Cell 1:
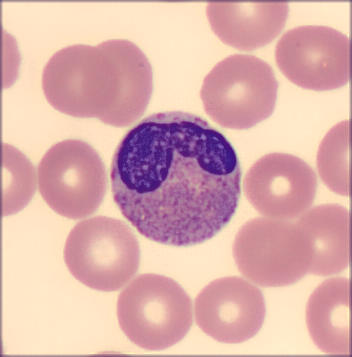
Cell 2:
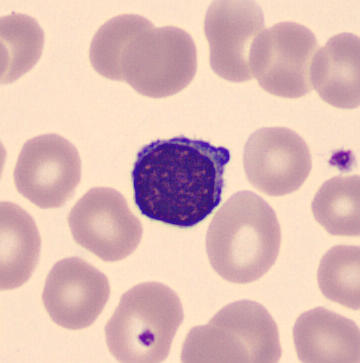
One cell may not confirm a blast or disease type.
Cells from blood smears; they may come from different patients.
Cell 1: eosinophil
Cell 2: marginal zone lymphoma cell